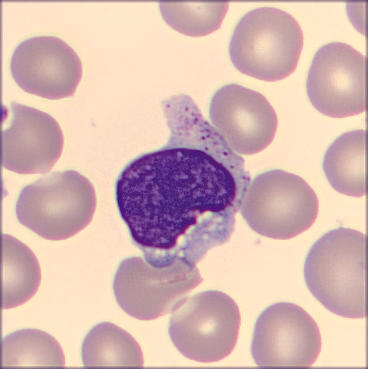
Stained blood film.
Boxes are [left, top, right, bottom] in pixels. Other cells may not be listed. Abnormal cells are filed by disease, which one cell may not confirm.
Large granular lymphocyte: [113, 109, 249, 273]